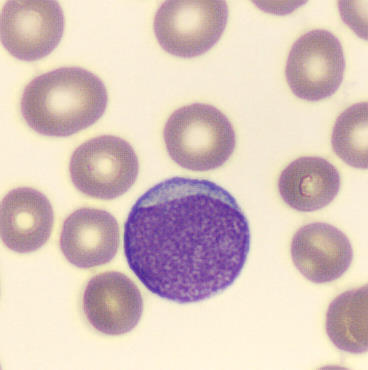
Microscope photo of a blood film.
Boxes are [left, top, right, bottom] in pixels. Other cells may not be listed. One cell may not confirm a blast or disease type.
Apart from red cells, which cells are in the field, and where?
Undifferentiated blast: [122, 173, 254, 306]